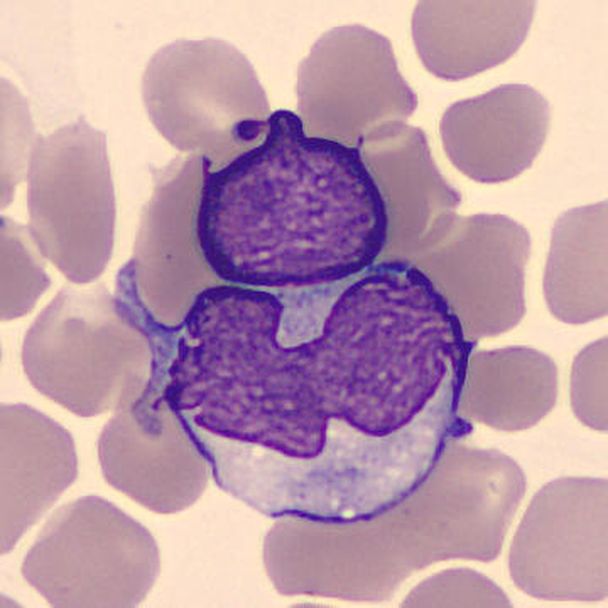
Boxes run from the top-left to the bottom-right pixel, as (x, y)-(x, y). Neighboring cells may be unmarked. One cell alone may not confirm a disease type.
Microscope photo of a blood film.
Lymphoblast: (129, 102)-(466, 528)